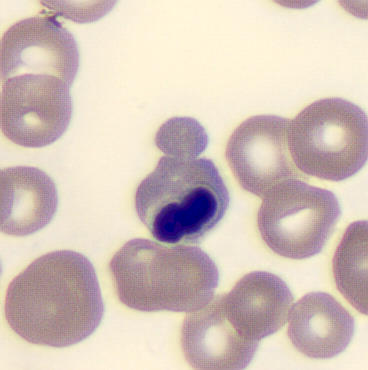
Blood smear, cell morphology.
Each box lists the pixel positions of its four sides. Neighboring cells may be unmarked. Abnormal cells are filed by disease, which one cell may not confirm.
Erythroblast: left=133, top=145, right=232, bottom=244